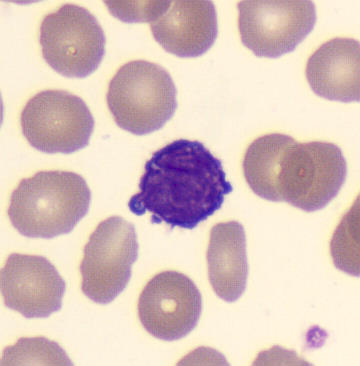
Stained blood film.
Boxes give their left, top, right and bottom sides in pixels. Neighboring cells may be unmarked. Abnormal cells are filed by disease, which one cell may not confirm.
left=129, top=135, right=233, bottom=231: lymphocyte